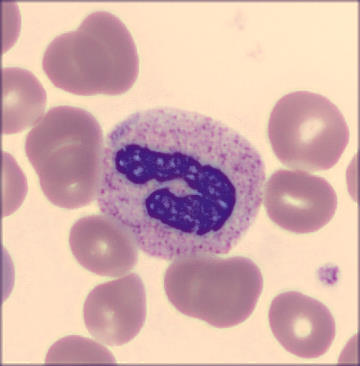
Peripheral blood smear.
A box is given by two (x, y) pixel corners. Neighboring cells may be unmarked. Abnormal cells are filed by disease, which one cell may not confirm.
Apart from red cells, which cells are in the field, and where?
Neutrophil: (95, 105)-(263, 263)